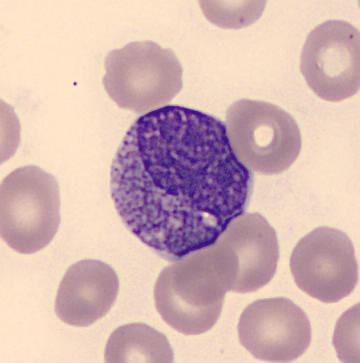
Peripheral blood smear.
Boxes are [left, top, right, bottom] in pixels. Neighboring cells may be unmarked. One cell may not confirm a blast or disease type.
[107, 99, 251, 261]: promyelocyte